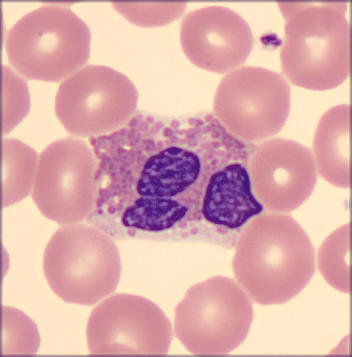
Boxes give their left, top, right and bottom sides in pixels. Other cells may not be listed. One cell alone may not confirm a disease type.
Blood smear, cell morphology.
left=84, top=106, right=260, bottom=249: eosinophil